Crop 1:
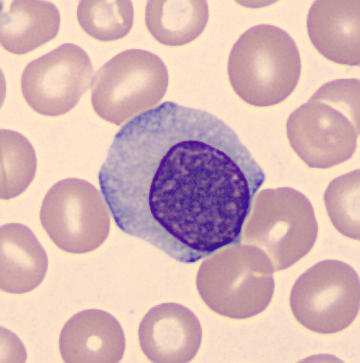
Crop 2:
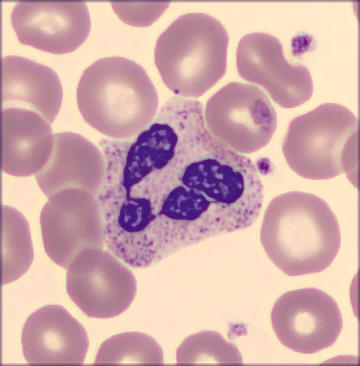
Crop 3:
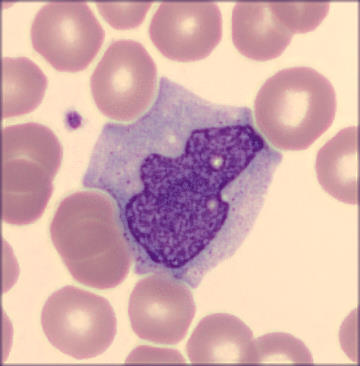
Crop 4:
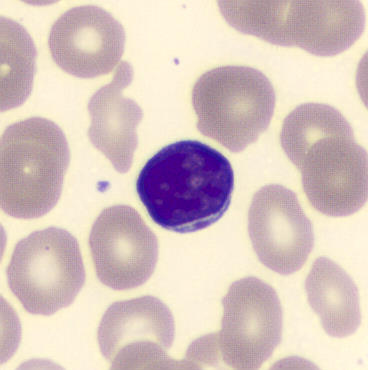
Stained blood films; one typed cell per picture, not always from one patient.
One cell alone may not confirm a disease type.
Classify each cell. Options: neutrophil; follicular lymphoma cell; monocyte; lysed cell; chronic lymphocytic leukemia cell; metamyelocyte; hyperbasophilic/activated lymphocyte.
Crop 1: hyperbasophilic/activated lymphocyte
Crop 2: neutrophil
Crop 3: monocyte
Crop 4: chronic lymphocytic leukemia cell